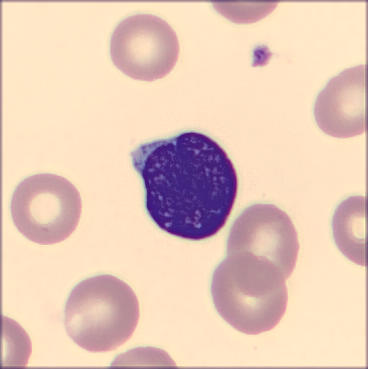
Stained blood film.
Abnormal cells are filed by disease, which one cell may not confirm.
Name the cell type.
Lymphoblast.